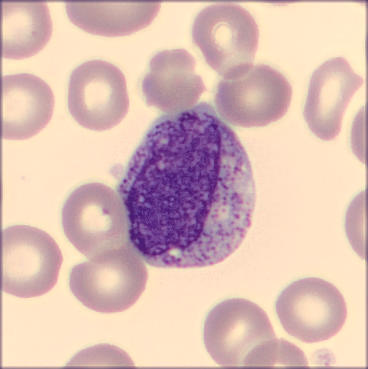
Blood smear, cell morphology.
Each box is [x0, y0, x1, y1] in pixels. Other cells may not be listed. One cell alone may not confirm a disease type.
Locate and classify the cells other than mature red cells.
Myelocyte: [113, 103, 257, 269]